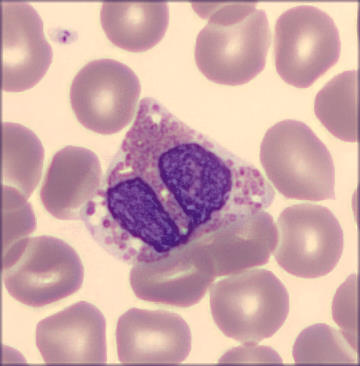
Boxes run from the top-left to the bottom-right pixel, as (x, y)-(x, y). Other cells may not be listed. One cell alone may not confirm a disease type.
Peripheral blood smear.
Eosinophil: (86, 102)-(233, 264)